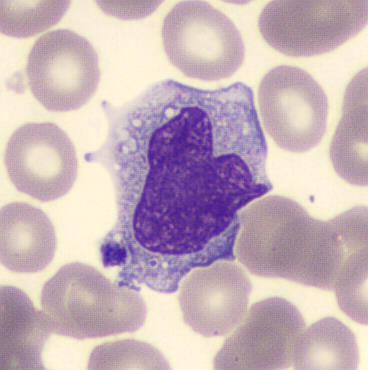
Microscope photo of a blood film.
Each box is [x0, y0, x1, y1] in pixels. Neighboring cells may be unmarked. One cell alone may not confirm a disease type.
[101, 80, 270, 293]: monocyte